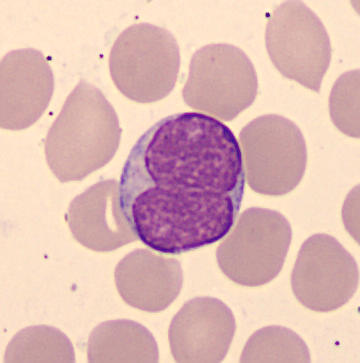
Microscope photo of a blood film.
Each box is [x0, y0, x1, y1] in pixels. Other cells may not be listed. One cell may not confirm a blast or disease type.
Mantle cell lymphoma cell: [117, 111, 247, 256]